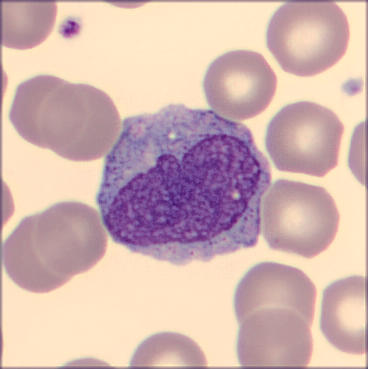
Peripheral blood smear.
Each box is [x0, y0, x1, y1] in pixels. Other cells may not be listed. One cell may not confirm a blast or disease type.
Monocyte: [96, 100, 270, 267]